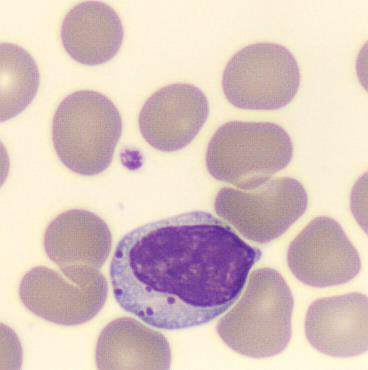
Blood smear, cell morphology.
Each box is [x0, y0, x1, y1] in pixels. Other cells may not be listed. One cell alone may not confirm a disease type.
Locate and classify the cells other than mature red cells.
Large granular lymphocyte: [107, 207, 259, 333]